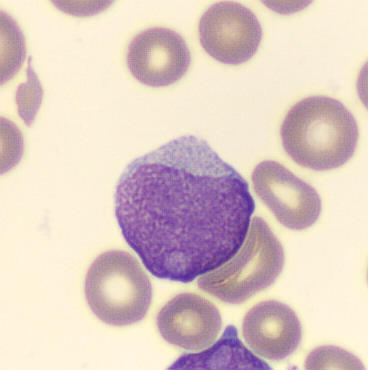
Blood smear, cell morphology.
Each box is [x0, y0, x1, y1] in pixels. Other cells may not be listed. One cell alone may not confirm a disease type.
Undifferentiated blast: [111, 135, 257, 284]
Undifferentiated blast: [153, 328, 283, 370]